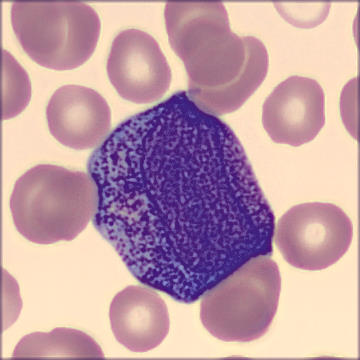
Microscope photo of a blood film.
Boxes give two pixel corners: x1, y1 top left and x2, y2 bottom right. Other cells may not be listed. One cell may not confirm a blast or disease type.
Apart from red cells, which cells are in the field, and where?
Promyelocyte: x1=86 y1=89 x2=272 y2=303